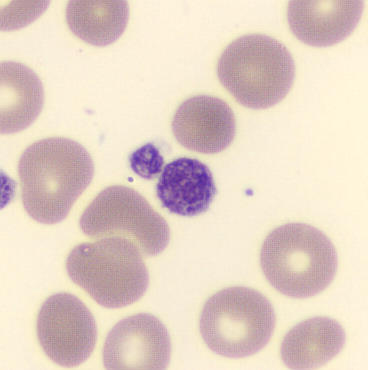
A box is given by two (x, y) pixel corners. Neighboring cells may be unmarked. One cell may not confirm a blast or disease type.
Blood smear, cell morphology.
Giant platelet: (154, 156)-(219, 217)